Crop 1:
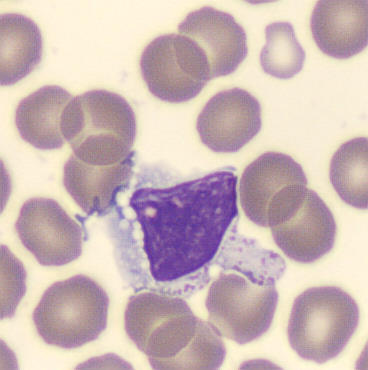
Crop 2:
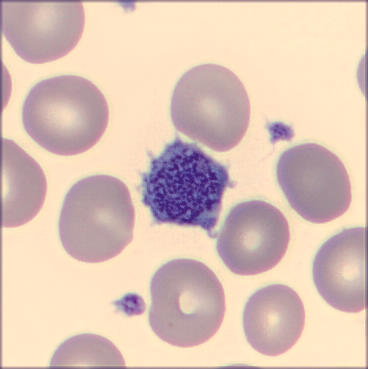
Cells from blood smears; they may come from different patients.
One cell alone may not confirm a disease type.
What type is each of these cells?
Crop 1: large granular lymphocyte
Crop 2: giant platelet